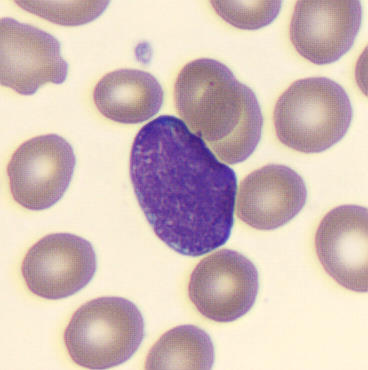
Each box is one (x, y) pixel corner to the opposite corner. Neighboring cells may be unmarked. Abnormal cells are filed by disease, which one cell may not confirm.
Stained blood film.
Lymphoblast: (125, 112) to (241, 261)